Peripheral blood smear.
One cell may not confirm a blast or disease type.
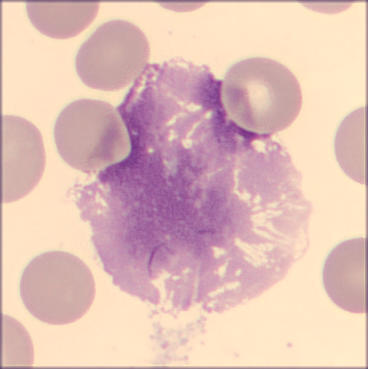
Lysed cell.